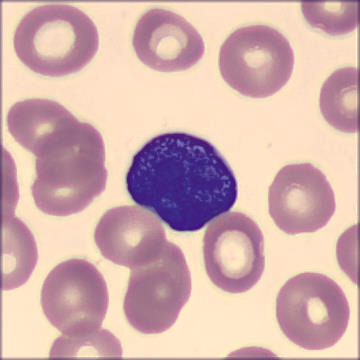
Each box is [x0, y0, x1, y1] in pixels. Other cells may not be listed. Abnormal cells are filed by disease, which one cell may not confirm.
Blood smear, cell morphology.
Undifferentiated blast: [125, 129, 238, 232]